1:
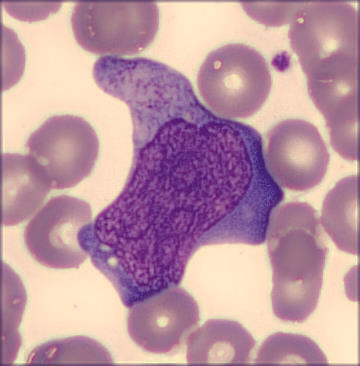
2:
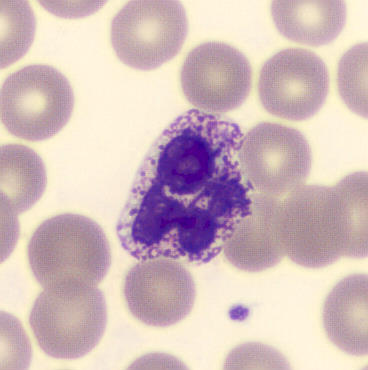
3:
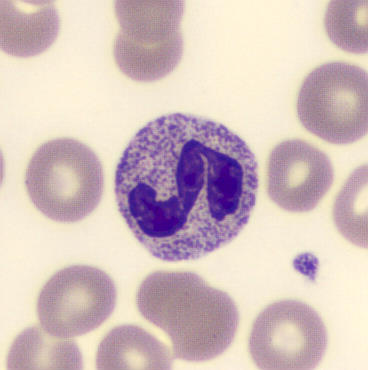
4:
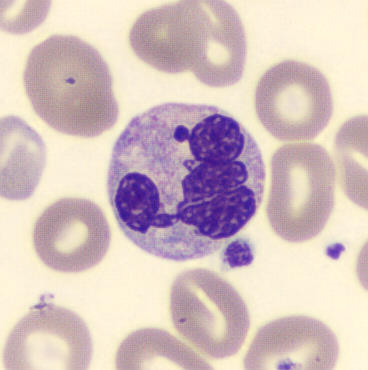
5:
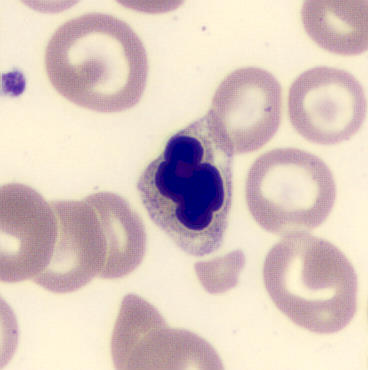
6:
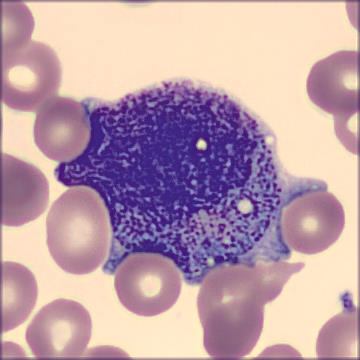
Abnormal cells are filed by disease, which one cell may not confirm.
Separate pictures from peripheral blood smears.
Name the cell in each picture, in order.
1: hyperbasophilic/activated lymphocyte
2: neutrophil
3: neutrophil
4: neutrophil
5: erythroblast
6: promyelocyte